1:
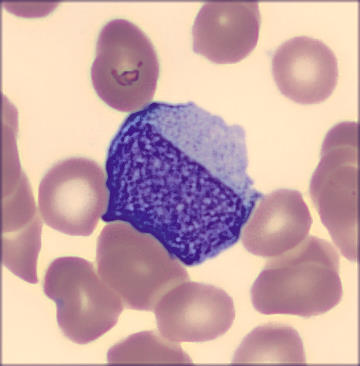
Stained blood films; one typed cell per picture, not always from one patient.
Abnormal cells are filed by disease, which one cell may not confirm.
Myeloblast.
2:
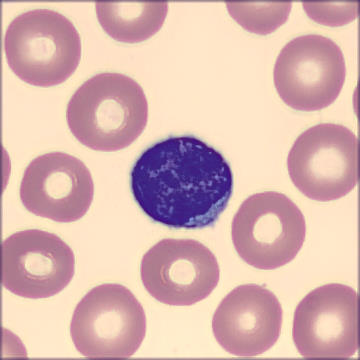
Chronic lymphocytic leukemia cell.